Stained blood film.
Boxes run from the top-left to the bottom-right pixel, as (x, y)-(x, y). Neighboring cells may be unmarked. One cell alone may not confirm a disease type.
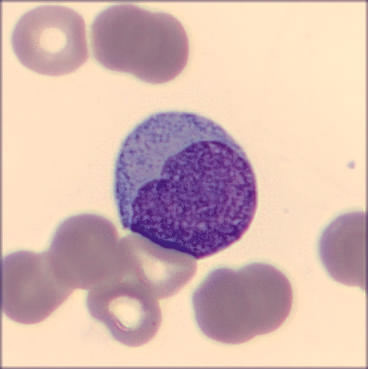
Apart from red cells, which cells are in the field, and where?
Myeloblast: (111, 110)-(259, 262)